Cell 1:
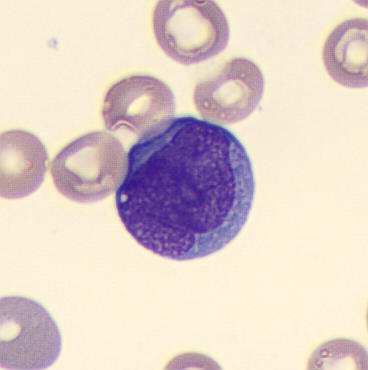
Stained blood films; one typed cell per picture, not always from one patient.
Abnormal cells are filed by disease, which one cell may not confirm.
Acute promyelocytic leukemia (AML-M3) cell.
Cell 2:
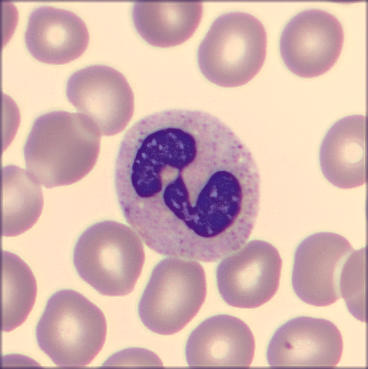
Neutrophil.
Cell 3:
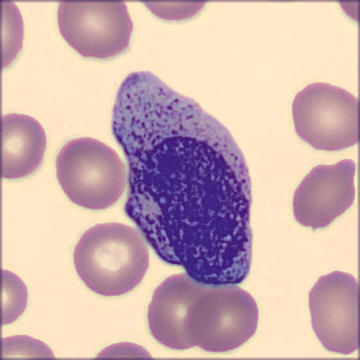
Acute promyelocytic leukemia (AML-M3) cell.
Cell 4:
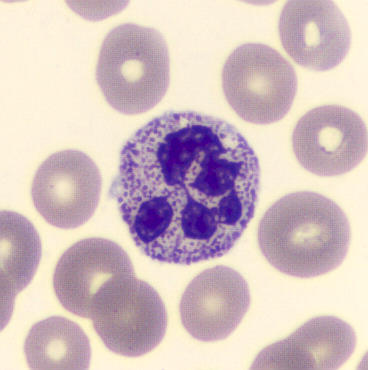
Neutrophil.
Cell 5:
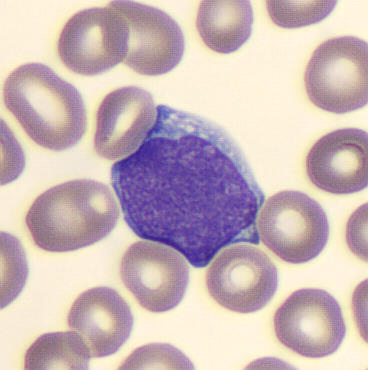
Myeloblast.
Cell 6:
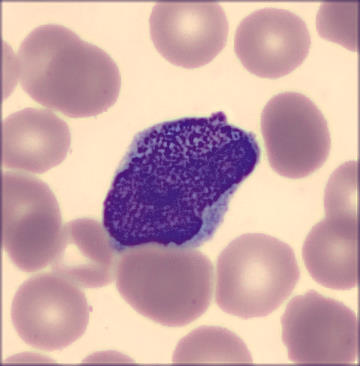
Acute promyelocytic leukemia (AML-M3) cell.